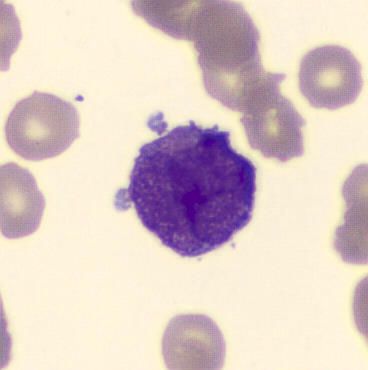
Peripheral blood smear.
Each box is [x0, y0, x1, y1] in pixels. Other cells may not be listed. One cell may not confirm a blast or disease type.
Acute promyelocytic leukemia (AML-M3) cell: [125, 119, 260, 261]